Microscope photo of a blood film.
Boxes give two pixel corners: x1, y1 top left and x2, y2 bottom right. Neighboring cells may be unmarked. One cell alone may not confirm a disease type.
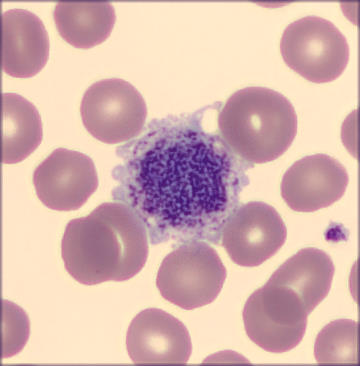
Giant platelet: x1=112 y1=110 x2=245 y2=248